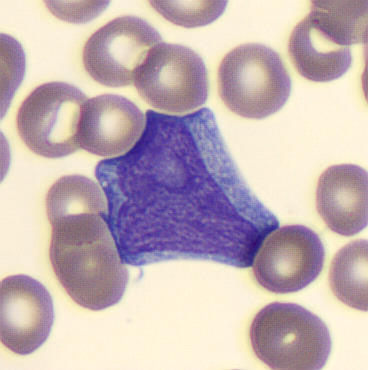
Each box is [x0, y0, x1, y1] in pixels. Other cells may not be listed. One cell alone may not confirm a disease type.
Blood smear, cell morphology.
Myeloblast: [91, 101, 282, 273]